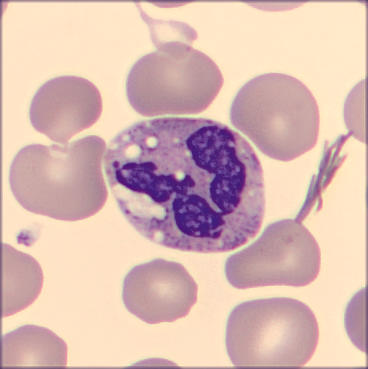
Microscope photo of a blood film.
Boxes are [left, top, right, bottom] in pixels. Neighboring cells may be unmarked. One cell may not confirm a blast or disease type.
Neutrophil: [102, 114, 266, 255]